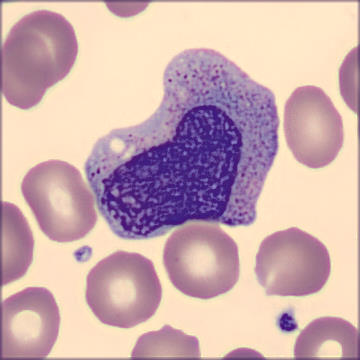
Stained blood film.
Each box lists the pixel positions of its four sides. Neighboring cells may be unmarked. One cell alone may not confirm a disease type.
Acute promyelocytic leukemia (AML-M3) cell: left=86, top=46, right=279, bottom=241